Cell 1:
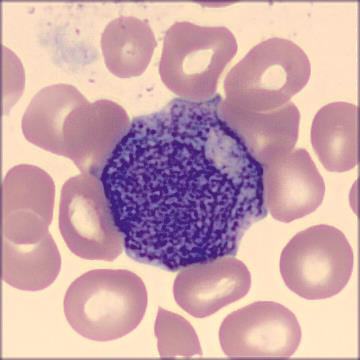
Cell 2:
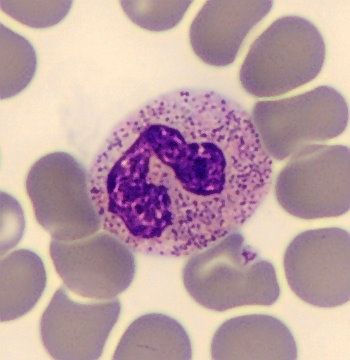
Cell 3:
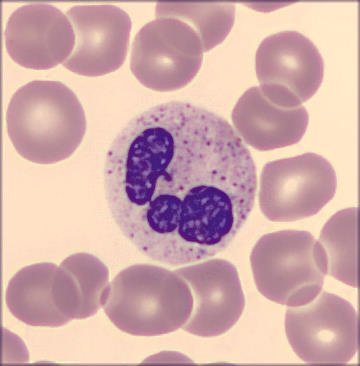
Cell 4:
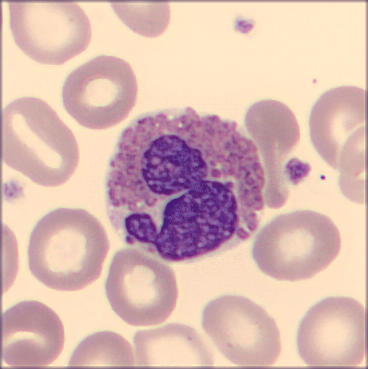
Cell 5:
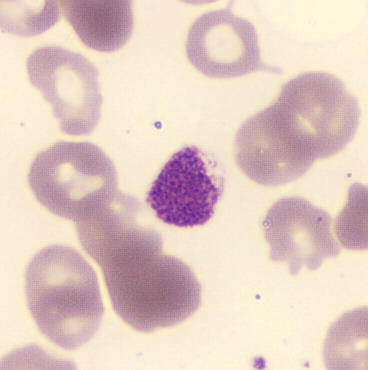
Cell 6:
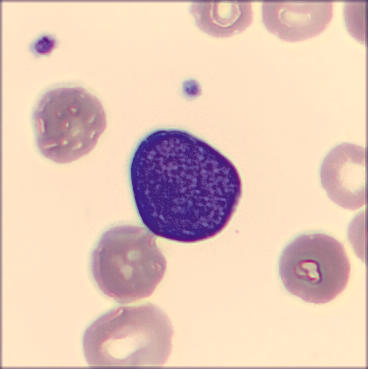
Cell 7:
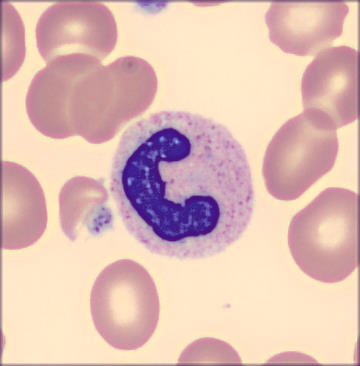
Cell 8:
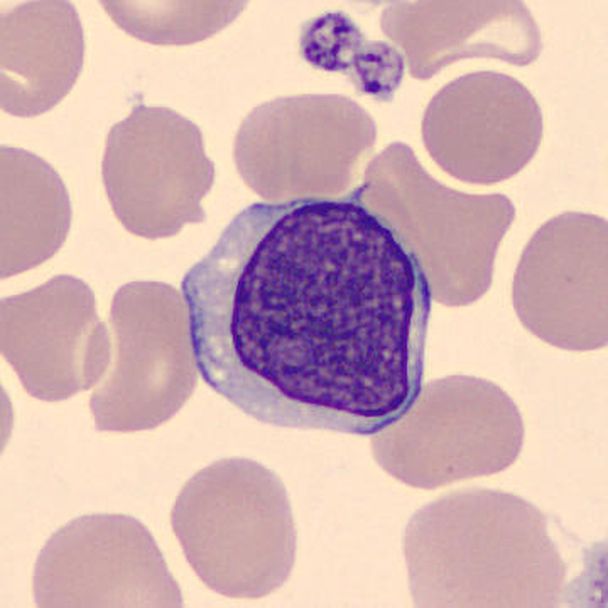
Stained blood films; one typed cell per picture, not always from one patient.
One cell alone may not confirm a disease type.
Cell 1: promyelocyte
Cell 2: neutrophil
Cell 3: neutrophil
Cell 4: eosinophil
Cell 5: giant platelet
Cell 6: lymphoblast
Cell 7: neutrophil
Cell 8: myeloblast